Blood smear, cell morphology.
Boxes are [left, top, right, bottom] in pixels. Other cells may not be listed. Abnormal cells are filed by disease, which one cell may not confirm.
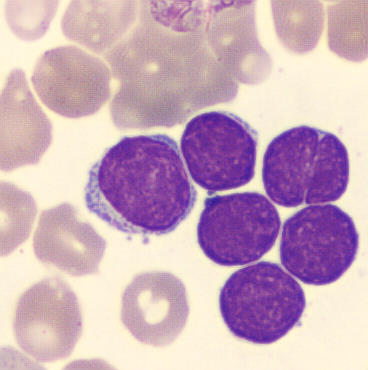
3 cells are marked: follicular lymphoma cell (3).
[83, 132, 196, 237]: follicular lymphoma cell
[178, 108, 258, 193]: follicular lymphoma cell
[259, 123, 350, 207]: follicular lymphoma cell